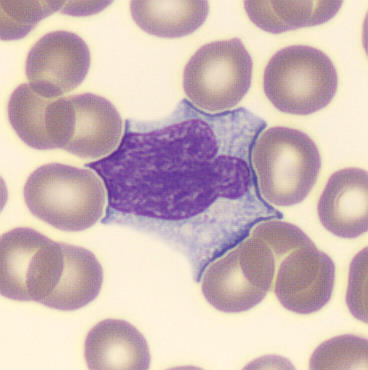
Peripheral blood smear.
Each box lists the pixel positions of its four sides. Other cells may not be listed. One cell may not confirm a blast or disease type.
left=89, top=95, right=278, bottom=282: hyperbasophilic/activated lymphocyte